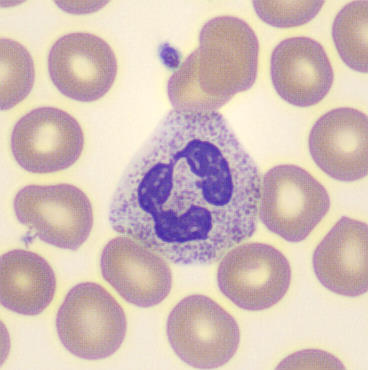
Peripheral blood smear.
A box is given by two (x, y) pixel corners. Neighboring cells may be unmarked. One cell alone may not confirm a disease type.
Neutrophil: (106, 105)-(264, 268)